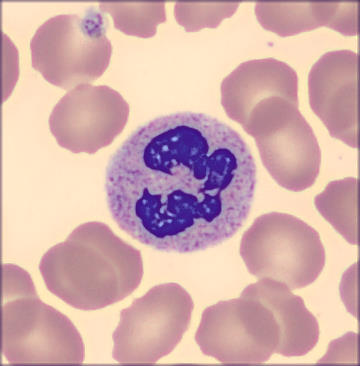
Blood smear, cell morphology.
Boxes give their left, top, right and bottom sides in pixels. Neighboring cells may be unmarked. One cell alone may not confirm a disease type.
left=103, top=106, right=257, bottom=254: neutrophil